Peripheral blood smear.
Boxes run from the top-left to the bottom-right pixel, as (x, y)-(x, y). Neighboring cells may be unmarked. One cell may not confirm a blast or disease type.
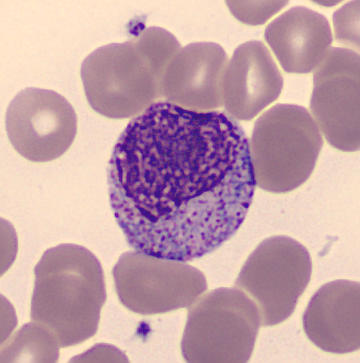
Myelocyte: (104, 100)-(257, 262)